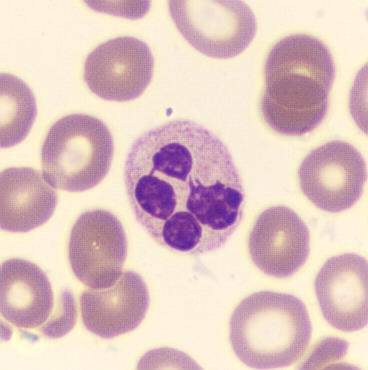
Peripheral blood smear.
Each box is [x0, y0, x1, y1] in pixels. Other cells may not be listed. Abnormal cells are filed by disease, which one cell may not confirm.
Neutrophil: [123, 118, 248, 256]